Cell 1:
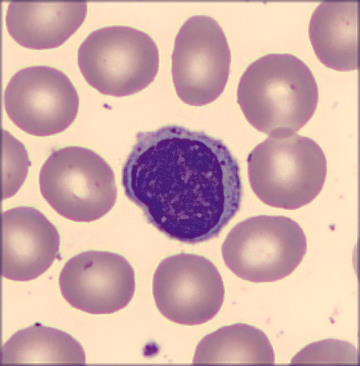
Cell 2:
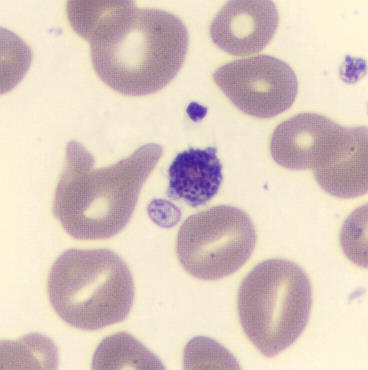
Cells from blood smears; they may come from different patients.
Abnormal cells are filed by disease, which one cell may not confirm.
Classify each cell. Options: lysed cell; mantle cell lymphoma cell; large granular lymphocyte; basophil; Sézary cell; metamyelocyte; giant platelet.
Cell 1: large granular lymphocyte
Cell 2: giant platelet